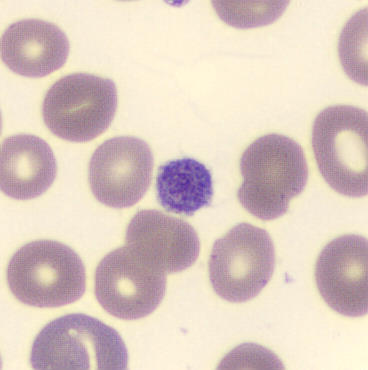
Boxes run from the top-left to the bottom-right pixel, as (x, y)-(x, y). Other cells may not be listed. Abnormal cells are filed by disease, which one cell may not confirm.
Blood smear, cell morphology.
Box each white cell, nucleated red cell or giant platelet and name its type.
Giant platelet: (156, 157)-(216, 214)